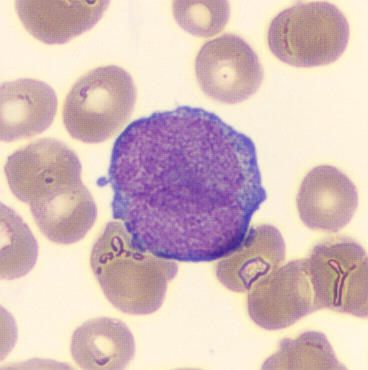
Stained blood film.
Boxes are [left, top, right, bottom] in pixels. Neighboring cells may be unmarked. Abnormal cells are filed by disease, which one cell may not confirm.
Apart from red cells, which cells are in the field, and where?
Acute promyelocytic leukemia (AML-M3) cell: [104, 100, 268, 263]